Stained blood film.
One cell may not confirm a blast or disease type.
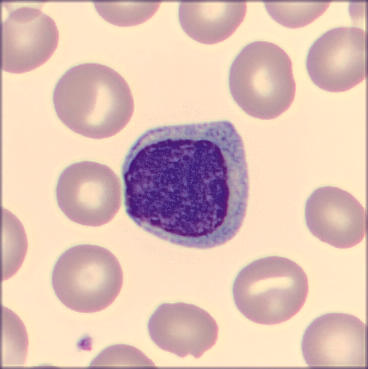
Chronic lymphocytic leukemia cell.